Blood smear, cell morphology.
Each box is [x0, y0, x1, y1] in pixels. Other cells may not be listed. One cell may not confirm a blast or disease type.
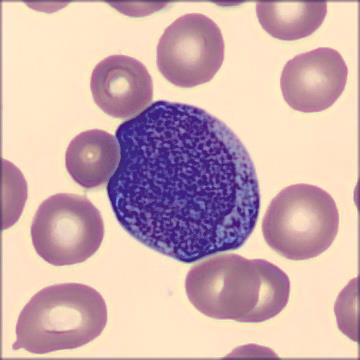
Acute promyelocytic leukemia (AML-M3) cell: [102, 99, 262, 264]